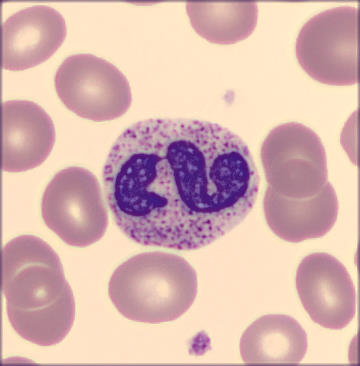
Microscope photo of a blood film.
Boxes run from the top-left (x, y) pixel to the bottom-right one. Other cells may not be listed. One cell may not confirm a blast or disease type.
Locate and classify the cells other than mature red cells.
Neutrophil: (100, 115) to (259, 253)